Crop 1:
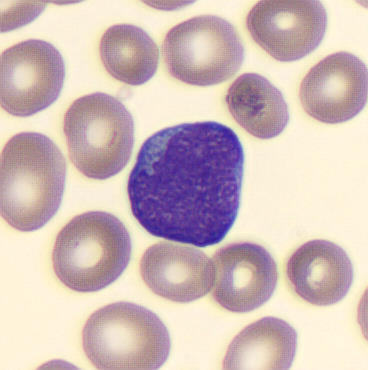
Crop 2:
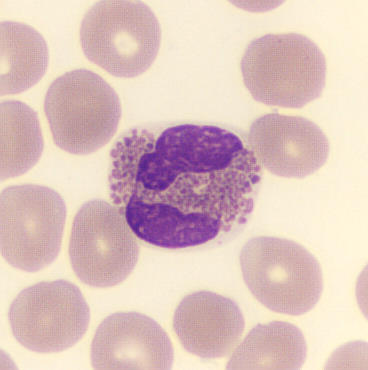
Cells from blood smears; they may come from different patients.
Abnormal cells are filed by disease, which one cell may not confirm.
Crop 1: myeloblast
Crop 2: eosinophil